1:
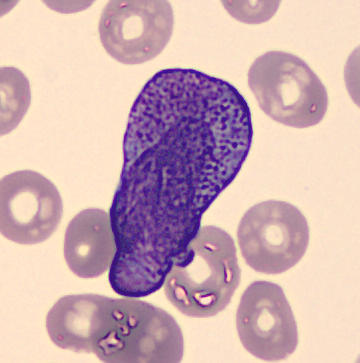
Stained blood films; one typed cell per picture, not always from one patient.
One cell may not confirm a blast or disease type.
Acute promyelocytic leukemia (AML-M3) cell.
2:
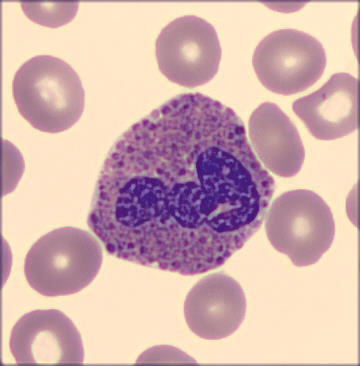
Eosinophil.
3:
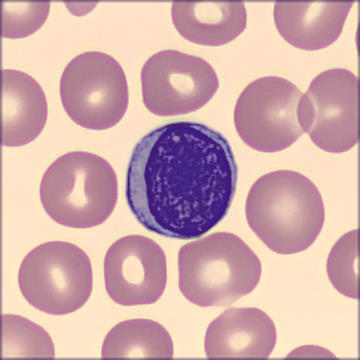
Chronic lymphocytic leukemia cell.